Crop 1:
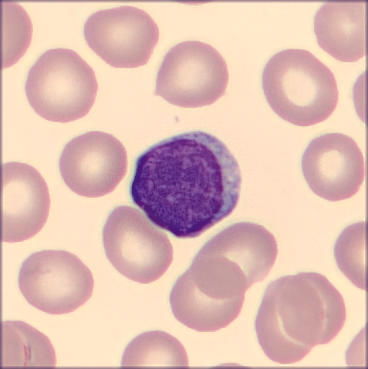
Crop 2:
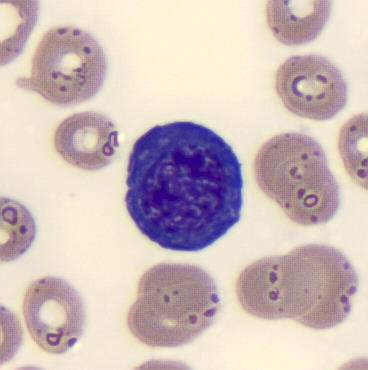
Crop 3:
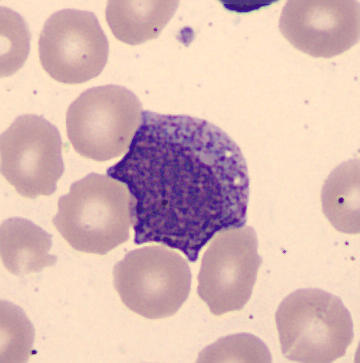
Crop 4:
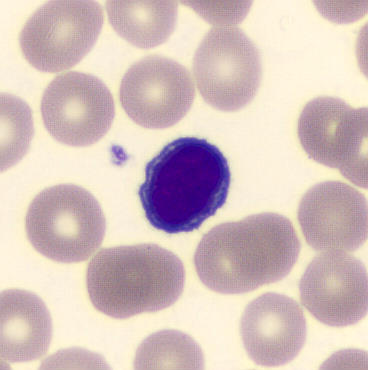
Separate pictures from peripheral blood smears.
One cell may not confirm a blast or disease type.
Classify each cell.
Crop 1: lymphocyte
Crop 2: erythroblast
Crop 3: myelocyte
Crop 4: lymphocyte